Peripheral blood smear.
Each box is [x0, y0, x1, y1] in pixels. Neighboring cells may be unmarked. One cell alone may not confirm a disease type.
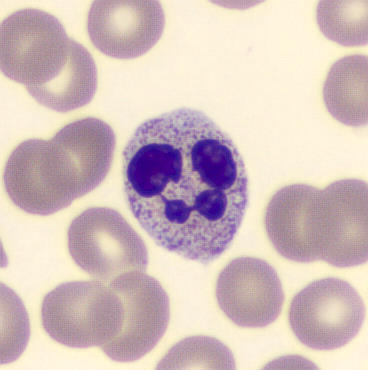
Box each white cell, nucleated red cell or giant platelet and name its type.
Neutrophil: [122, 105, 252, 263]